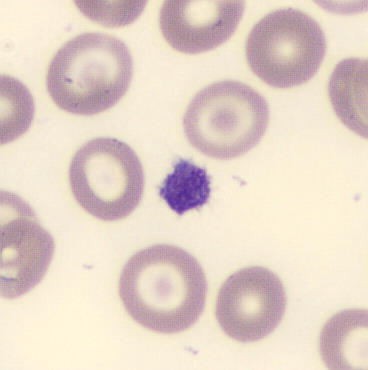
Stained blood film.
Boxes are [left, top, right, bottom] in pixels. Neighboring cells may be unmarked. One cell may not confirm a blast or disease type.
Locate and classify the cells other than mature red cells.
Giant platelet: [154, 156, 213, 218]